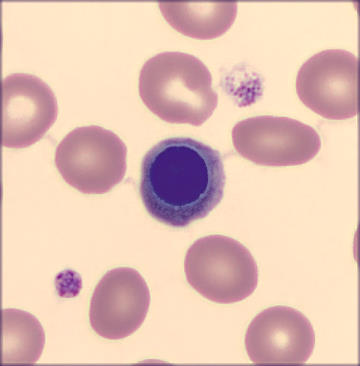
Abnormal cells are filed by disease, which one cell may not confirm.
Stained blood film.
The cell is an erythroblast.